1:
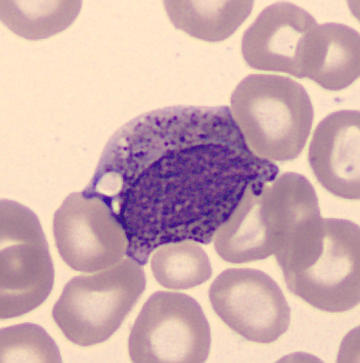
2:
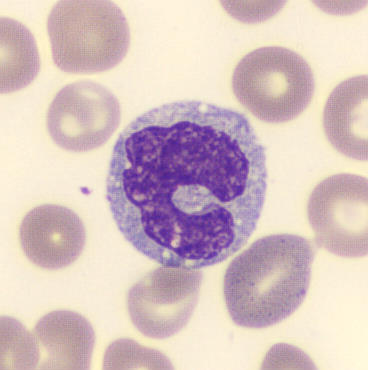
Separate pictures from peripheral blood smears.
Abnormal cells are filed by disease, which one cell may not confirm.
1: myelocyte
2: monocyte